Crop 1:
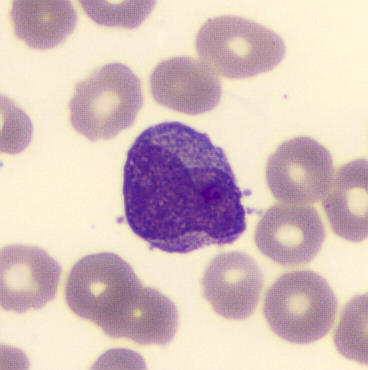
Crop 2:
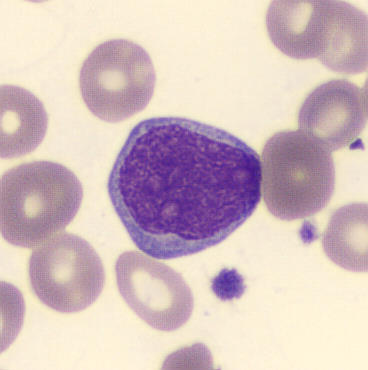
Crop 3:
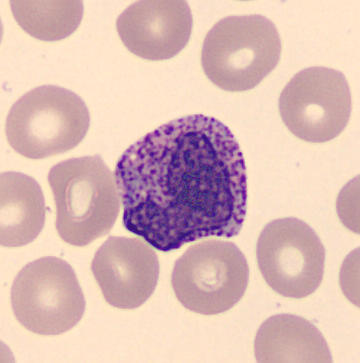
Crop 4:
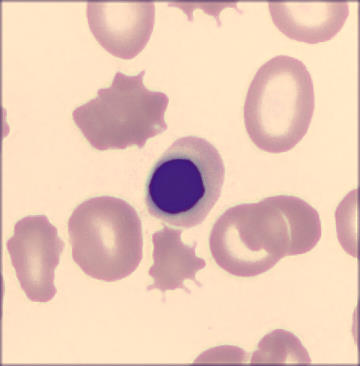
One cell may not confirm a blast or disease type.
Separate pictures from peripheral blood smears.
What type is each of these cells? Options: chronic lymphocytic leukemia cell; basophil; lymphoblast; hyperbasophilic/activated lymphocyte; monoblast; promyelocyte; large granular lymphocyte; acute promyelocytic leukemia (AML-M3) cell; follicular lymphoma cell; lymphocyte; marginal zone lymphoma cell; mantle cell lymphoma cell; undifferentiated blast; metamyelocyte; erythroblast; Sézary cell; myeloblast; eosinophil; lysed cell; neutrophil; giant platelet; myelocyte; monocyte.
Crop 1: acute promyelocytic leukemia (AML-M3) cell
Crop 2: myeloblast
Crop 3: metamyelocyte
Crop 4: erythroblast